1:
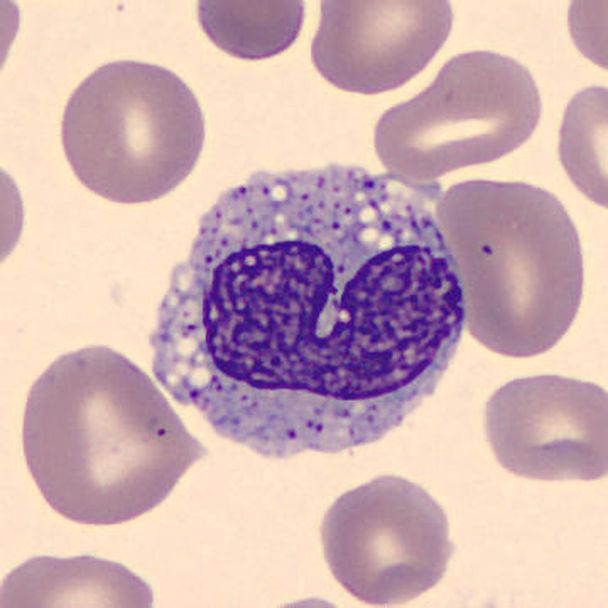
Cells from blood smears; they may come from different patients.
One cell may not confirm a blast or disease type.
Monocyte.
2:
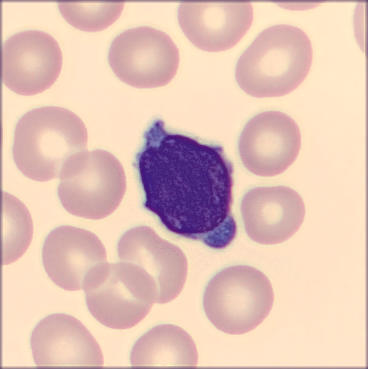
Sézary cell.
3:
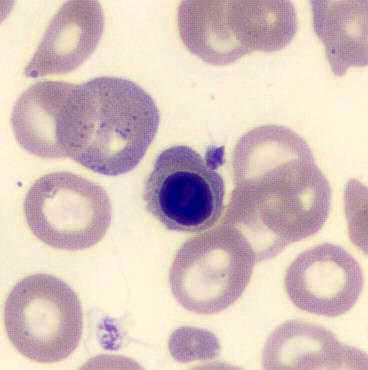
Erythroblast.
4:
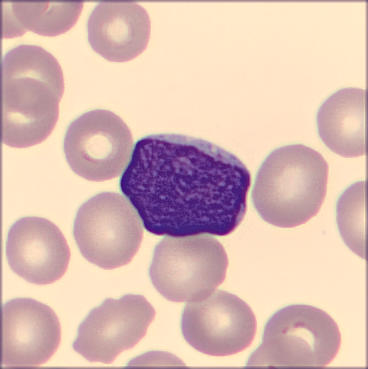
Lymphoblast.